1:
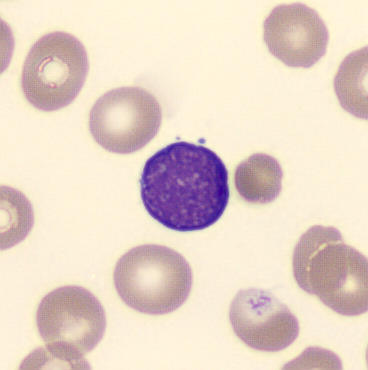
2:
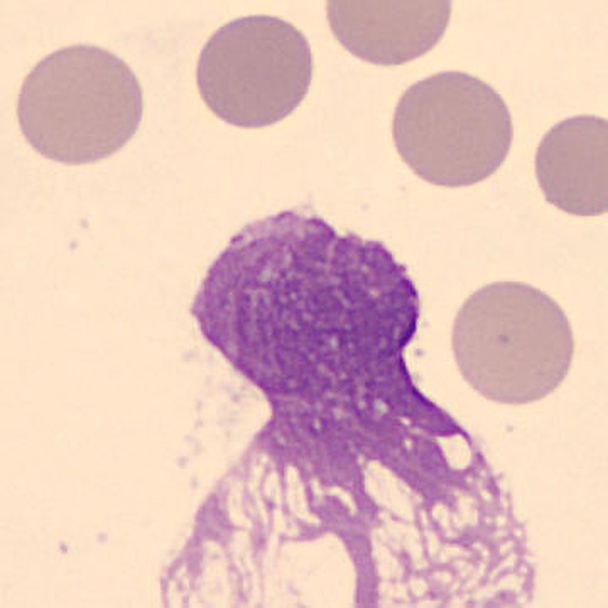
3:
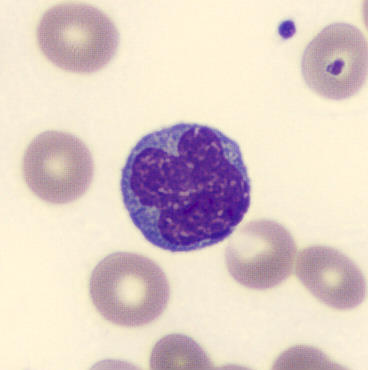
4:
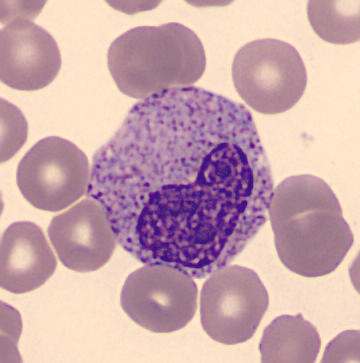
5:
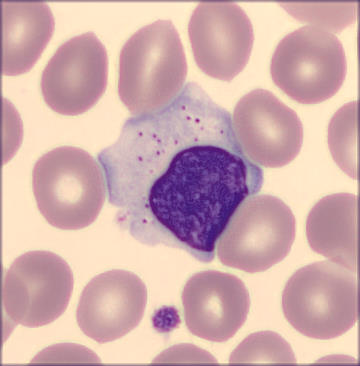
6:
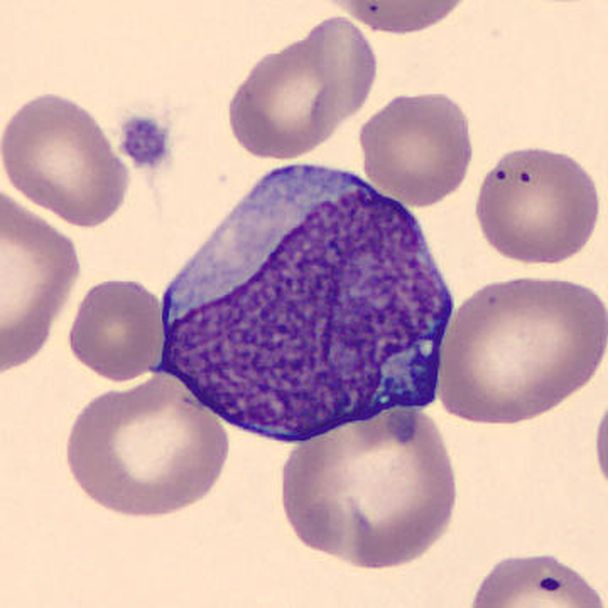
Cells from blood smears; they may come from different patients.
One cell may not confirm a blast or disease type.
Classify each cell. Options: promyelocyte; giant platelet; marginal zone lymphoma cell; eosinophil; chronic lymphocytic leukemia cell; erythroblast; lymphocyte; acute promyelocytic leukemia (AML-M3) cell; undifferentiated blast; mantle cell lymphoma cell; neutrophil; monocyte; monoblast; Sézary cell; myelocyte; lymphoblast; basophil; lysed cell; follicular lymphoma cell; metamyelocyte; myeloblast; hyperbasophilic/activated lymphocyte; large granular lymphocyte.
1: lymphoblast
2: lysed cell
3: monocyte
4: metamyelocyte
5: large granular lymphocyte
6: myeloblast